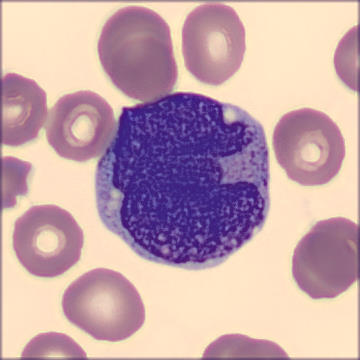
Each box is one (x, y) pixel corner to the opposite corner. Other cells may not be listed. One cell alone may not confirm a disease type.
Microscope photo of a blood film.
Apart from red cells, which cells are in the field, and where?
Acute promyelocytic leukemia (AML-M3) cell: (92, 88) to (274, 272)